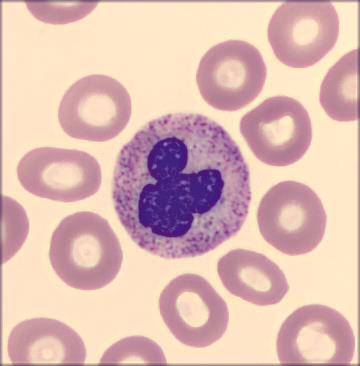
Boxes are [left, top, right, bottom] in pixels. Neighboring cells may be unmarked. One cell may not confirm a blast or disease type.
Microscope photo of a blood film.
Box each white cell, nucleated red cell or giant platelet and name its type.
Neutrophil: [109, 111, 252, 261]